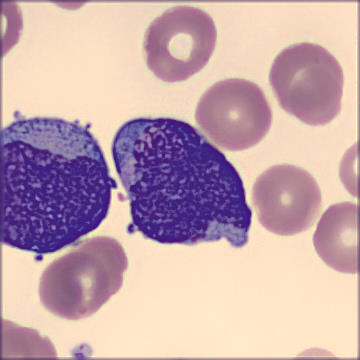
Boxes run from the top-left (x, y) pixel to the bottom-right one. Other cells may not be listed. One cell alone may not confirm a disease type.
Peripheral blood smear.
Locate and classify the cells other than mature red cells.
Monoblast: (0, 116) to (96, 234)
Undifferentiated blast: (110, 114) to (252, 248)